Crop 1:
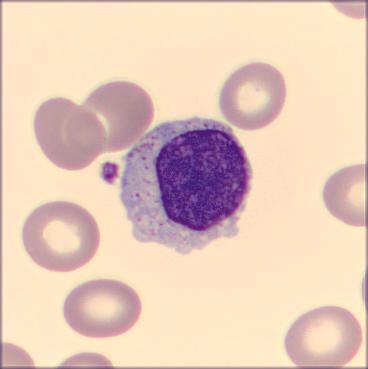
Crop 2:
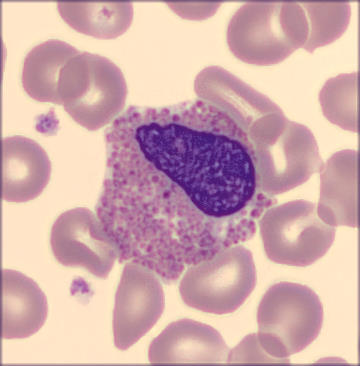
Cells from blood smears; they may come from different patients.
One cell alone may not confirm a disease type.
Crop 1: large granular lymphocyte
Crop 2: eosinophil